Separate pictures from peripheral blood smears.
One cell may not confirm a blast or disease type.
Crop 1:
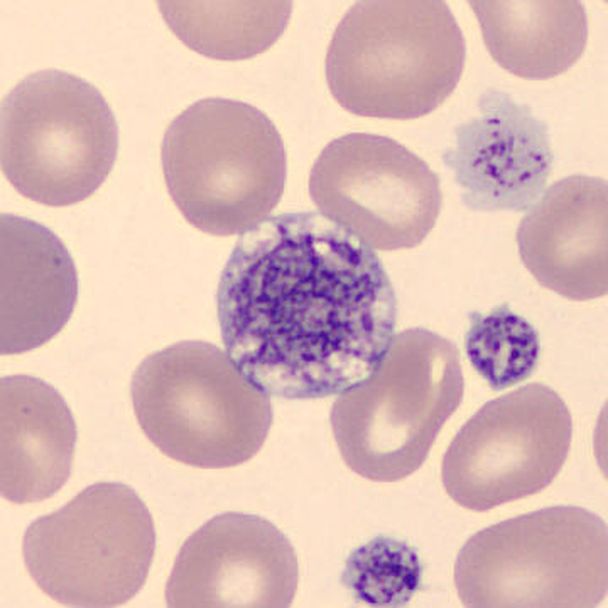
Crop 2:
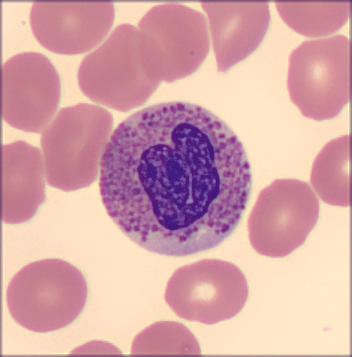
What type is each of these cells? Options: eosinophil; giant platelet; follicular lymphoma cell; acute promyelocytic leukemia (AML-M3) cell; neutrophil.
Crop 1: giant platelet
Crop 2: eosinophil